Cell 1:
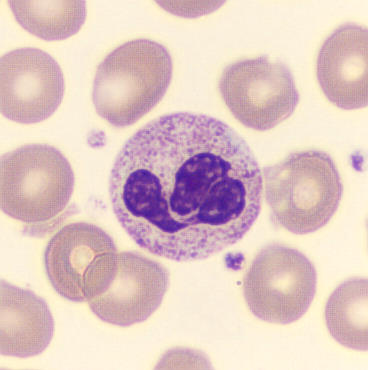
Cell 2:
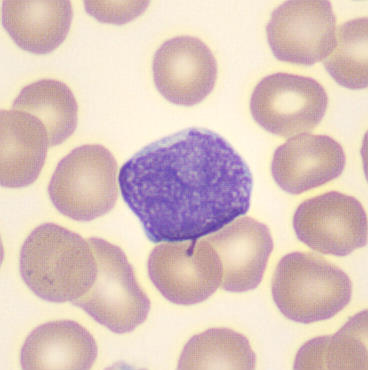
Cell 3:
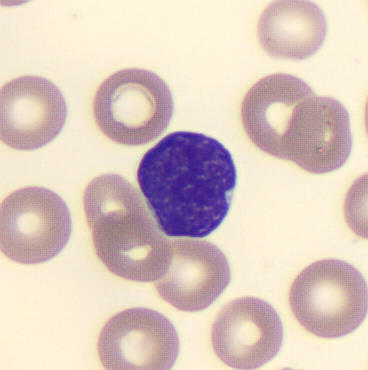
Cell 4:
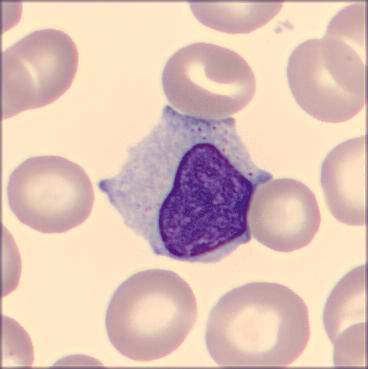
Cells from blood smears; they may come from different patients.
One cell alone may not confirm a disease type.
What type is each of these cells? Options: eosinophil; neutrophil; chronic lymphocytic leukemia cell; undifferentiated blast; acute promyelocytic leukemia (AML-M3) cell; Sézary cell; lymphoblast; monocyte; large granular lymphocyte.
Cell 1: neutrophil
Cell 2: undifferentiated blast
Cell 3: lymphoblast
Cell 4: large granular lymphocyte